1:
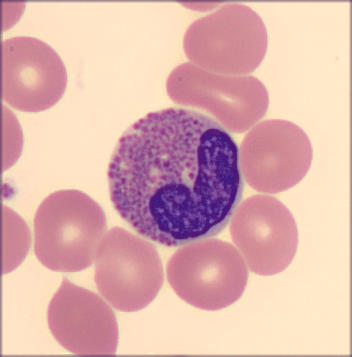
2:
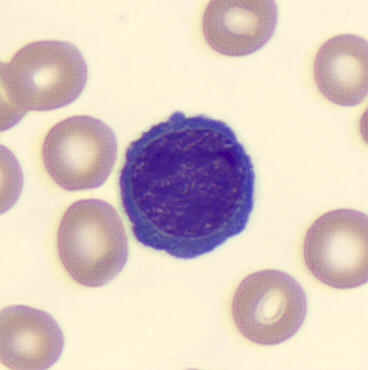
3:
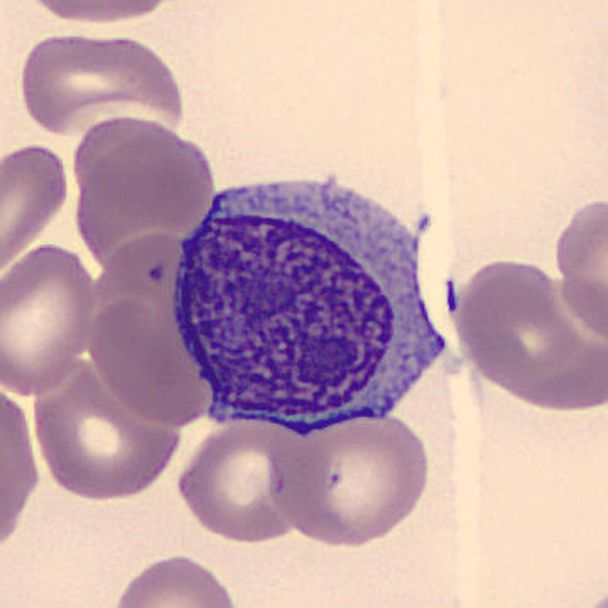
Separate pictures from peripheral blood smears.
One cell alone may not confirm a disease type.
1: eosinophil
2: erythroblast
3: monoblast